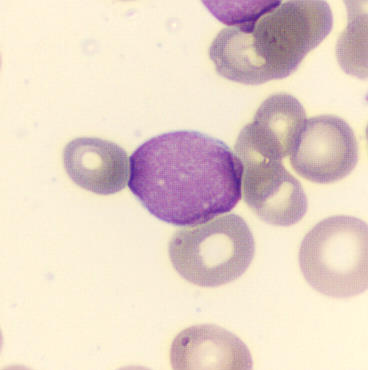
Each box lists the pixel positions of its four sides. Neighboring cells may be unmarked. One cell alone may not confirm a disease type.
Peripheral blood smear.
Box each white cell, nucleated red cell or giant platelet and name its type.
Lymphoblast: left=127, top=127, right=244, bottom=227